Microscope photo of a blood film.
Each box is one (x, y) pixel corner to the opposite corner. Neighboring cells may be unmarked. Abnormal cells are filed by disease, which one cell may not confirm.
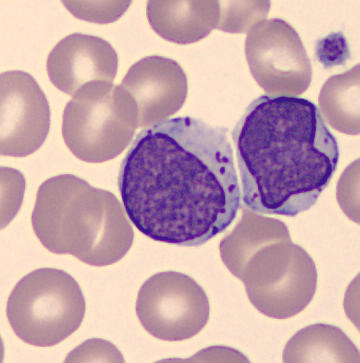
Large granular lymphocyte: (119, 114) to (239, 249)
Large granular lymphocyte: (232, 94) to (338, 216)